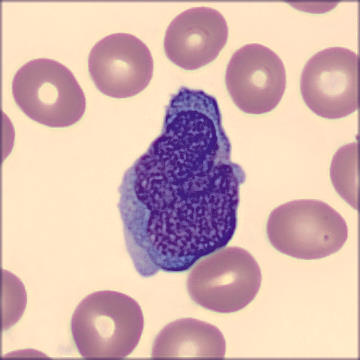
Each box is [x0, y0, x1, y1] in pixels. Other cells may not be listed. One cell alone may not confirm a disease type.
Blood smear, cell morphology.
Acute promyelocytic leukemia (AML-M3) cell: [116, 85, 246, 278]